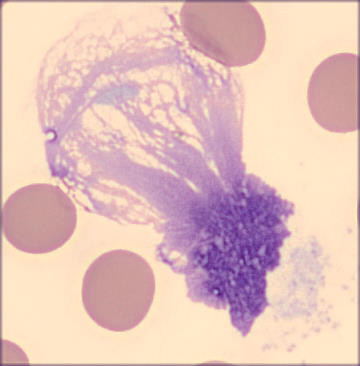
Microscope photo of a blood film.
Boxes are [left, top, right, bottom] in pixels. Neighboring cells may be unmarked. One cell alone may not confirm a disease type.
[158, 174, 296, 338]: lysed cell